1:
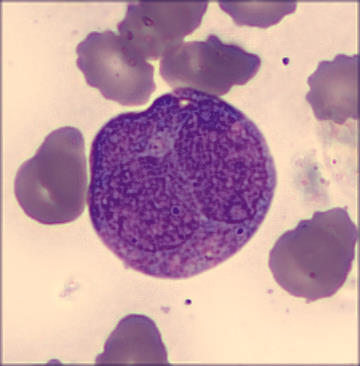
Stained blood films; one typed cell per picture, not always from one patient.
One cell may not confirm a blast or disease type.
Acute promyelocytic leukemia (AML-M3) cell.
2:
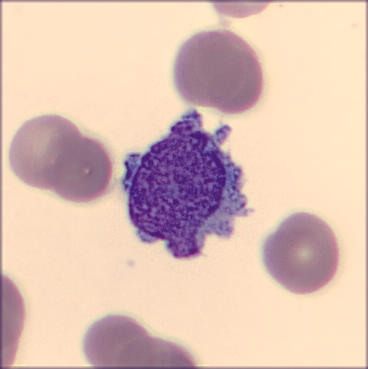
Myeloblast.
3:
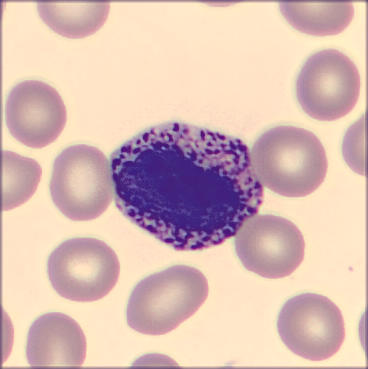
Basophil.